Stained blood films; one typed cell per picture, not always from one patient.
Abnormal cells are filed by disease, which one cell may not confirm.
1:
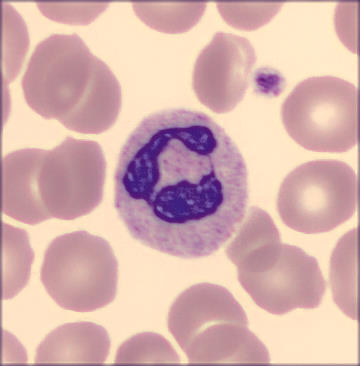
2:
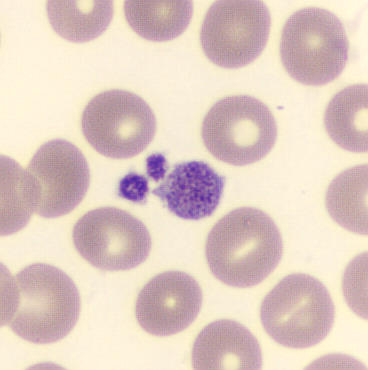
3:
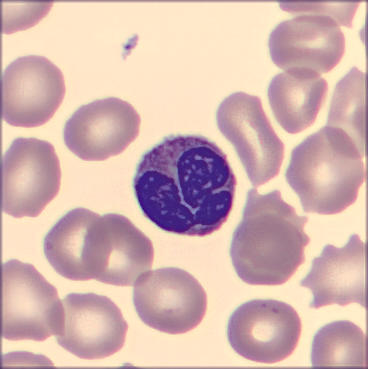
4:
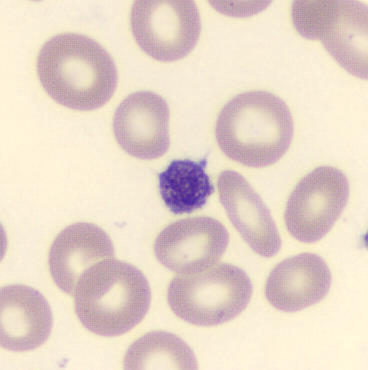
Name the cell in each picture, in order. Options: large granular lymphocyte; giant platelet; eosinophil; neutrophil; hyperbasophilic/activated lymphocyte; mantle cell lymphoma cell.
1: neutrophil
2: giant platelet
3: eosinophil
4: giant platelet